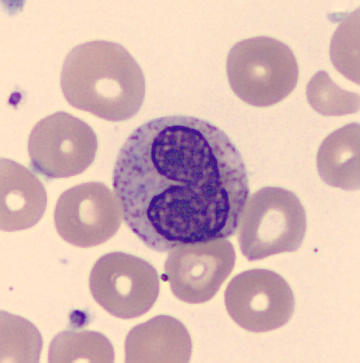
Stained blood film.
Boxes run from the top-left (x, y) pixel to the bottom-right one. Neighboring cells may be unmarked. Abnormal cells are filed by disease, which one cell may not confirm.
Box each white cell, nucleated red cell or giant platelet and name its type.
Metamyelocyte: (109, 114) to (249, 255)